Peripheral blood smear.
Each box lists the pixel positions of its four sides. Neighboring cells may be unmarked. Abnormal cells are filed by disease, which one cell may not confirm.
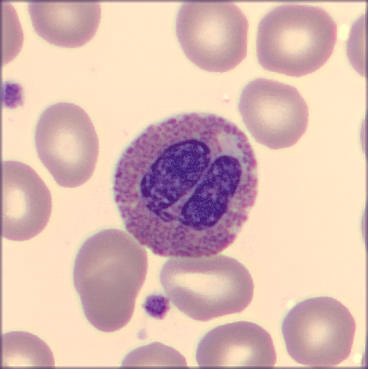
Eosinophil: left=111, top=108, right=259, bottom=258